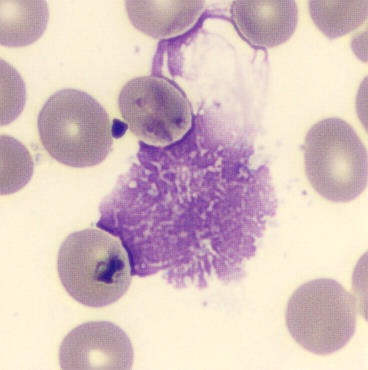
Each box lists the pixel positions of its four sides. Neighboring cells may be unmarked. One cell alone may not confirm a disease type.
Peripheral blood smear.
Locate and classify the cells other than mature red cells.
Lysed cell: left=97, top=124, right=271, bottom=289